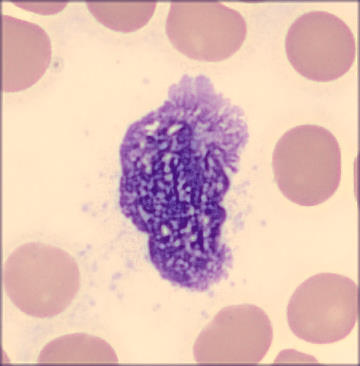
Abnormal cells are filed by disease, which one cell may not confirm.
Blood smear, cell morphology.
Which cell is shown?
Lysed cell.